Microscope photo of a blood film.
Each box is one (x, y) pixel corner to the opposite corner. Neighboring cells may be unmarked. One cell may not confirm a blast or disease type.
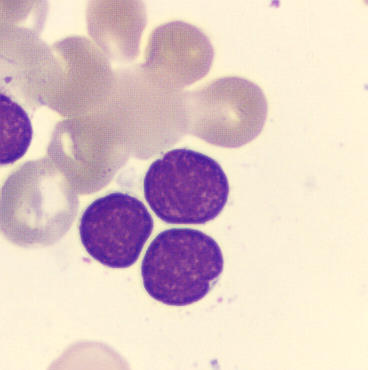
3 cells are marked: follicular lymphoma cell (3).
Follicular lymphoma cell: (77, 189) to (155, 270)
Follicular lymphoma cell: (139, 224) to (227, 309)
Follicular lymphoma cell: (141, 145) to (233, 228)